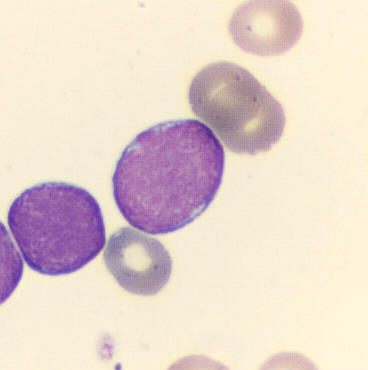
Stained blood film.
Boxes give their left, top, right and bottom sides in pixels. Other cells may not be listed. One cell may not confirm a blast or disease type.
Lymphoblast: left=6, top=178, right=107, bottom=276
Lymphoblast: left=111, top=116, right=226, bottom=238